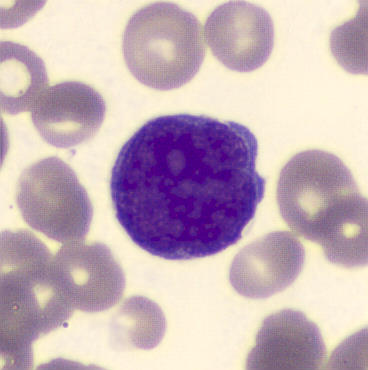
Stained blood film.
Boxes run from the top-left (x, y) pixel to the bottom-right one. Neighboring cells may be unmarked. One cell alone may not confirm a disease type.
Monoblast: (107, 109) to (267, 262)